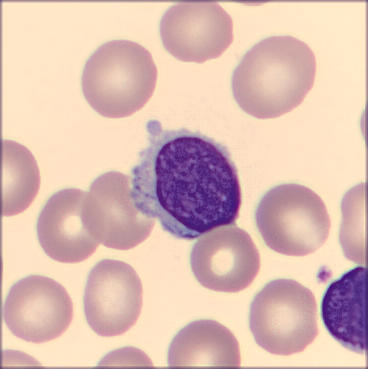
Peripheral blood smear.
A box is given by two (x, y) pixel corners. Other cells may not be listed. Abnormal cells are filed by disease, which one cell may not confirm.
(132, 123)-(241, 240): lymphocyte